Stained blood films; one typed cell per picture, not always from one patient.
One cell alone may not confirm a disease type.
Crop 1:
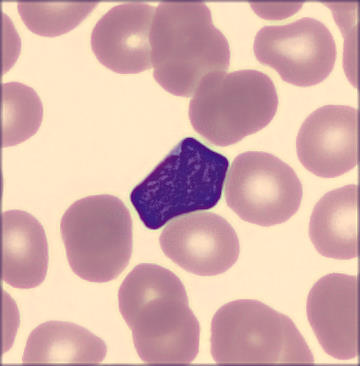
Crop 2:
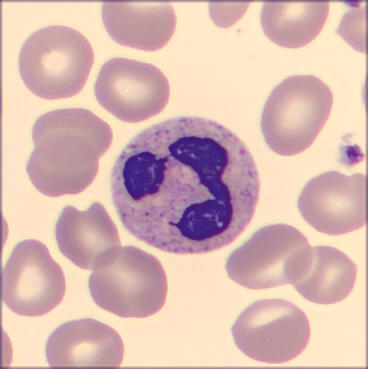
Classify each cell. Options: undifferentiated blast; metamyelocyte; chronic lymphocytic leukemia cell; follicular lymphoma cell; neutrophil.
Crop 1: follicular lymphoma cell
Crop 2: neutrophil